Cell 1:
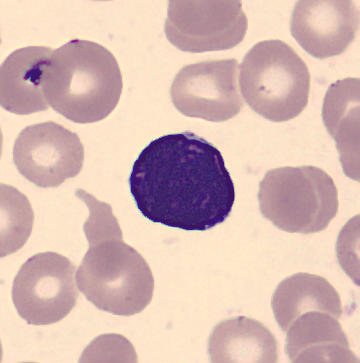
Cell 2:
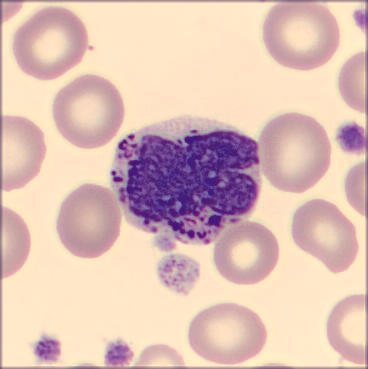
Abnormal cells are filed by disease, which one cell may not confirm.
Separate pictures from peripheral blood smears.
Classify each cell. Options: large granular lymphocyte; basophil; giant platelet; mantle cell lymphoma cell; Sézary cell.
Cell 1: Sézary cell
Cell 2: basophil